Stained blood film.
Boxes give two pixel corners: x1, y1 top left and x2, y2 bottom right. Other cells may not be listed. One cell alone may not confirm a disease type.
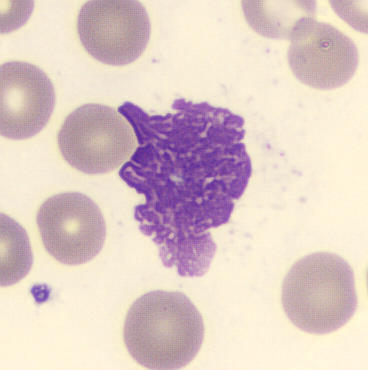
Lysed cell: x1=116 y1=96 x2=255 y2=278